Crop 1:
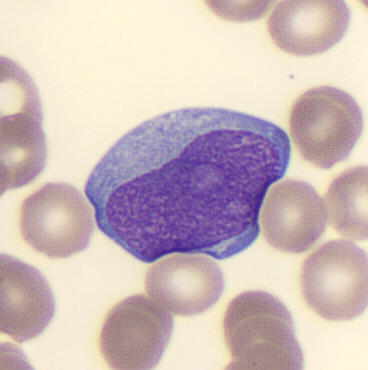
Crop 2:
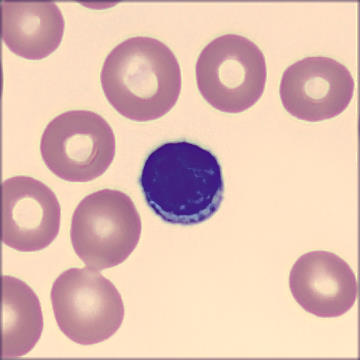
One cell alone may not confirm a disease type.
Cells from blood smears; they may come from different patients.
Crop 1: undifferentiated blast
Crop 2: chronic lymphocytic leukemia cell